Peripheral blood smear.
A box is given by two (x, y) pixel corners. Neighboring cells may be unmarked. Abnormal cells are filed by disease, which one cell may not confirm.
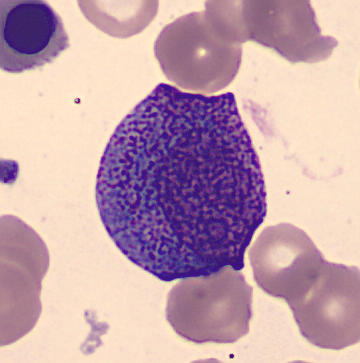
Promyelocyte: (91, 81)-(262, 285)